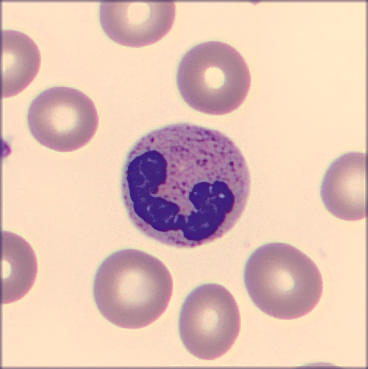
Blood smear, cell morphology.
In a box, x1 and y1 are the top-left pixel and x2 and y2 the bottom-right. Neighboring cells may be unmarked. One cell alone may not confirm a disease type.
x1=119 y1=121 x2=252 y2=250: neutrophil